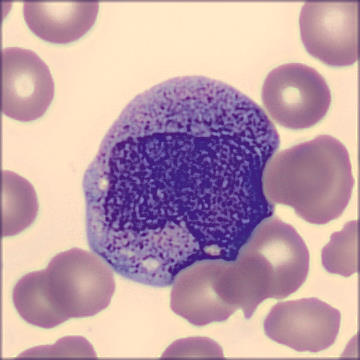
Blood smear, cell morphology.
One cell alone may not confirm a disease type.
Acute promyelocytic leukemia (AML-M3) cell.